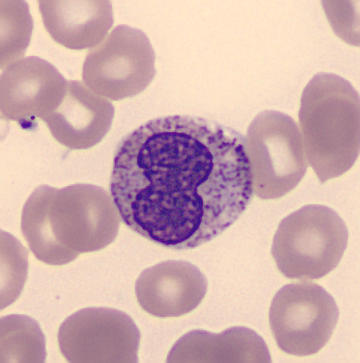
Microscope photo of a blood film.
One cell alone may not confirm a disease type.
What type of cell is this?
This is a metamyelocyte.